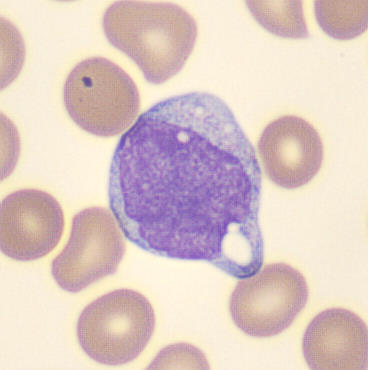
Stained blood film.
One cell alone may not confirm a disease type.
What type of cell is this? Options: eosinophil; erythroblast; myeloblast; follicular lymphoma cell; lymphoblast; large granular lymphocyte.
This is a myeloblast.